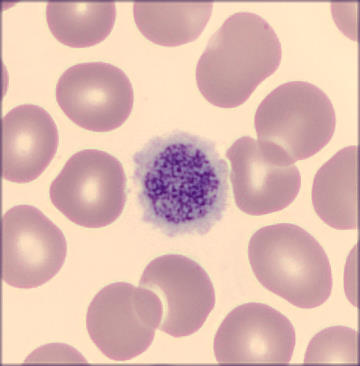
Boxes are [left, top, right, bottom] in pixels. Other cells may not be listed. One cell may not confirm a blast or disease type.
Peripheral blood smear.
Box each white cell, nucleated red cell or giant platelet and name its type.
Giant platelet: [132, 131, 229, 238]